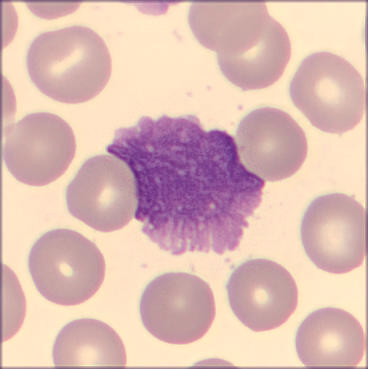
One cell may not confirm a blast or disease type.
Blood smear, cell morphology.
The cell is a lysed cell.